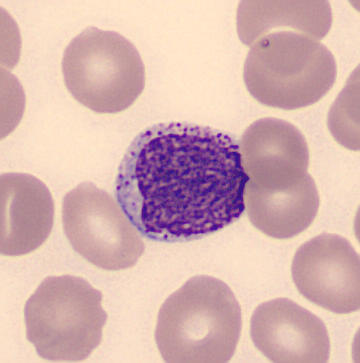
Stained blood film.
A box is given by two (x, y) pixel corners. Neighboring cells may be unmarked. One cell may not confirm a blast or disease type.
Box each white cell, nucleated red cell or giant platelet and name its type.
Myelocyte: (114, 118)-(250, 244)